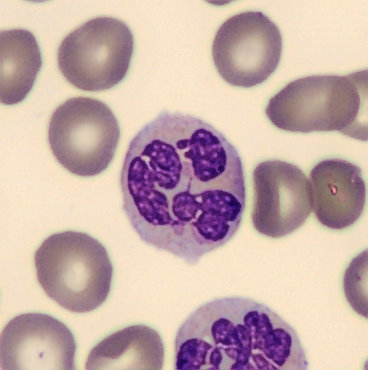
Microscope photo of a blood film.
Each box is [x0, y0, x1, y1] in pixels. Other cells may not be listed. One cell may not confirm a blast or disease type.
[118, 109, 249, 265]: neutrophil